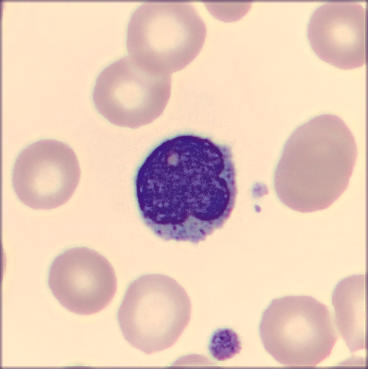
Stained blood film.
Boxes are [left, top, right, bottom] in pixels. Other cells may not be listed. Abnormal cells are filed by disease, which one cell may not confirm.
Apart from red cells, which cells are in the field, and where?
Large granular lymphocyte: [132, 131, 238, 244]